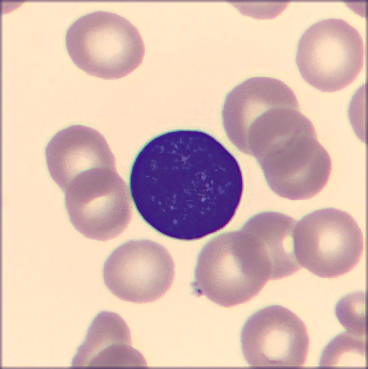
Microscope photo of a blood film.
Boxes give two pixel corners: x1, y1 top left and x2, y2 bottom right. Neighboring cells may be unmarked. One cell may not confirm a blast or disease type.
Lymphoblast: x1=128 y1=126 x2=243 y2=241